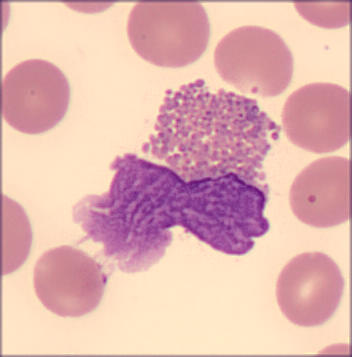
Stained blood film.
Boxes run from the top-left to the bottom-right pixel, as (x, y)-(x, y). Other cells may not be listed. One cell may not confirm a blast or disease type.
Lysed cell: (85, 73)-(307, 172)
Lysed cell: (88, 172)-(269, 255)